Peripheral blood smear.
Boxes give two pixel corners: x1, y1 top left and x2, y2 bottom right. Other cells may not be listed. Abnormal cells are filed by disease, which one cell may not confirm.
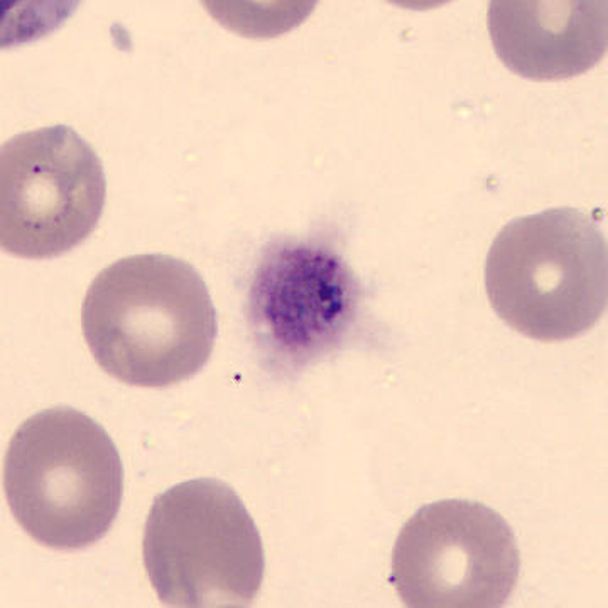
Giant platelet: x1=241 y1=236 x2=363 y2=378